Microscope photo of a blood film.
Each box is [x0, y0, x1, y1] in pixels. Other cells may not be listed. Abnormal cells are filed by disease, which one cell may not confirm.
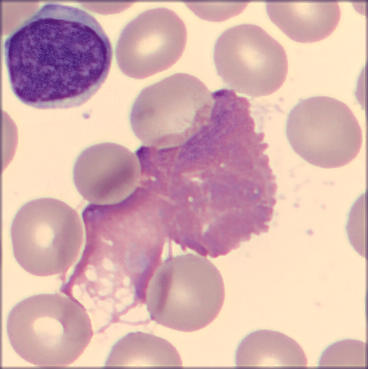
Chronic lymphocytic leukemia cell: [0, 2, 141, 108]
Lysed cell: [57, 93, 285, 318]